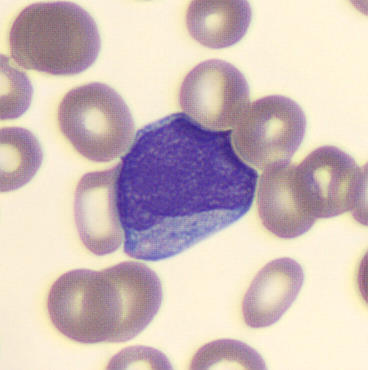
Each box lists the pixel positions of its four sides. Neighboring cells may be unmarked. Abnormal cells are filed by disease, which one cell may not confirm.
Peripheral blood smear.
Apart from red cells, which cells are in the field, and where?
Myeloblast: left=107, top=110, right=262, bottom=266